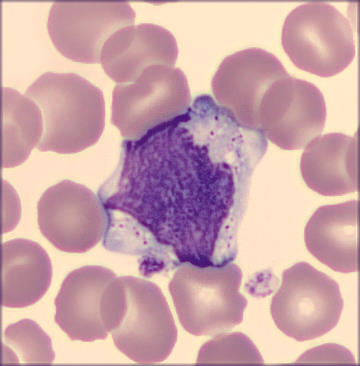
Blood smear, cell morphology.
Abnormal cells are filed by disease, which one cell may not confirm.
Cell type: monocyte.